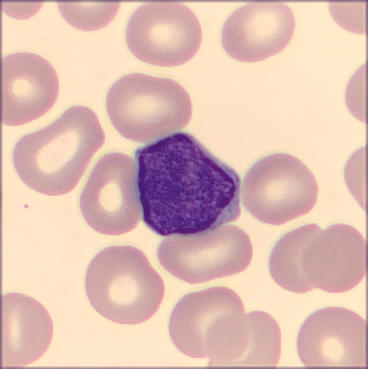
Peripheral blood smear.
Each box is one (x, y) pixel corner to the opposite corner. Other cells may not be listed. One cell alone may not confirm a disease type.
Lymphocyte: (130, 129) to (242, 237)